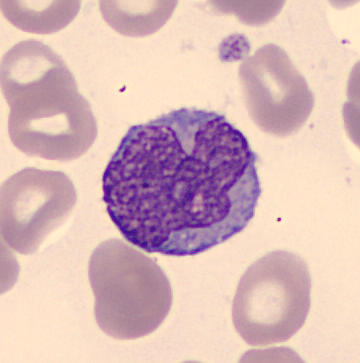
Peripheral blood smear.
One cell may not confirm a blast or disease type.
Mantle cell lymphoma cell.